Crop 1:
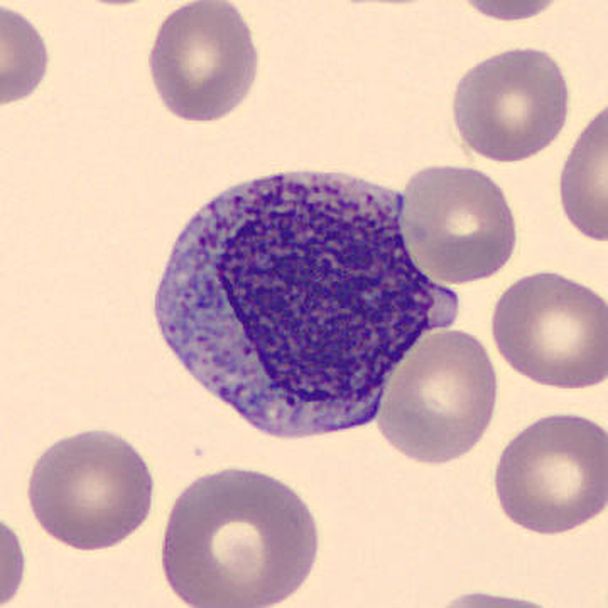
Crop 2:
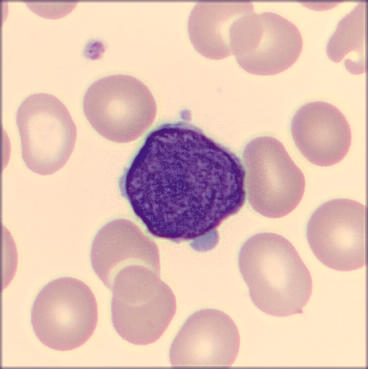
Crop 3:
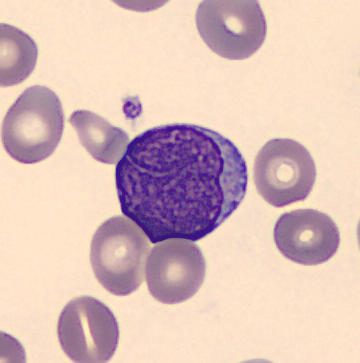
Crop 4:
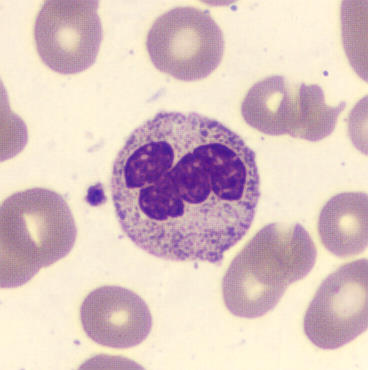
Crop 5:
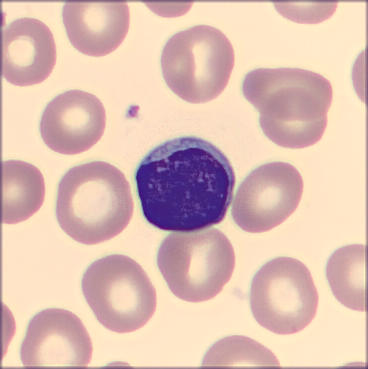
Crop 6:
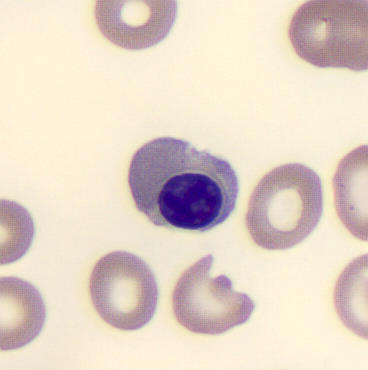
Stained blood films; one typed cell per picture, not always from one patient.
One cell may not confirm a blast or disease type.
Crop 1: myelocyte
Crop 2: Sézary cell
Crop 3: lymphoblast
Crop 4: neutrophil
Crop 5: chronic lymphocytic leukemia cell
Crop 6: erythroblast